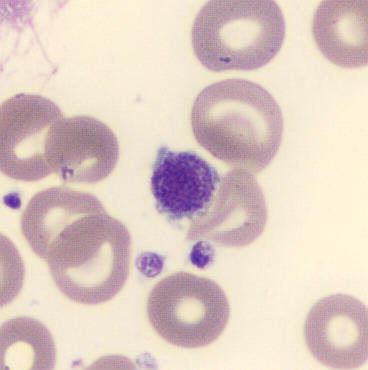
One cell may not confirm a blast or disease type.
Microscope photo of a blood film.
Giant platelet.